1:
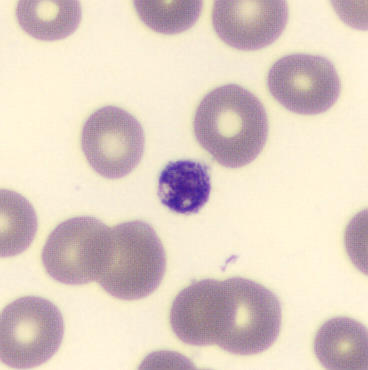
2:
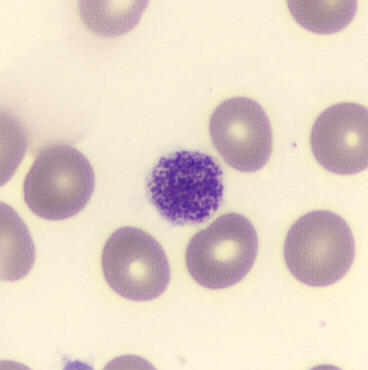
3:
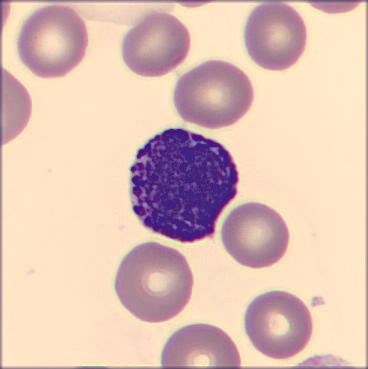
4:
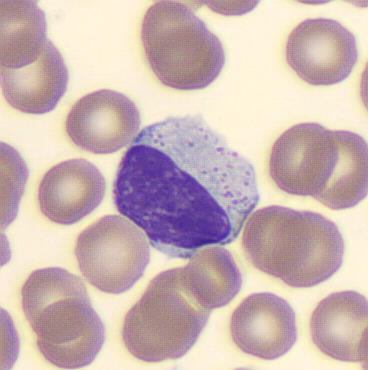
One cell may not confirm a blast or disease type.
Stained blood films; one typed cell per picture, not always from one patient.
1: giant platelet
2: giant platelet
3: basophil
4: large granular lymphocyte